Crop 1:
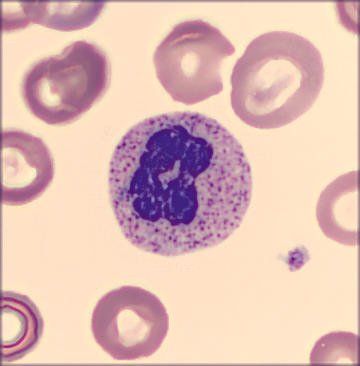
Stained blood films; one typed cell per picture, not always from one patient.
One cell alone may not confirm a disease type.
Neutrophil.
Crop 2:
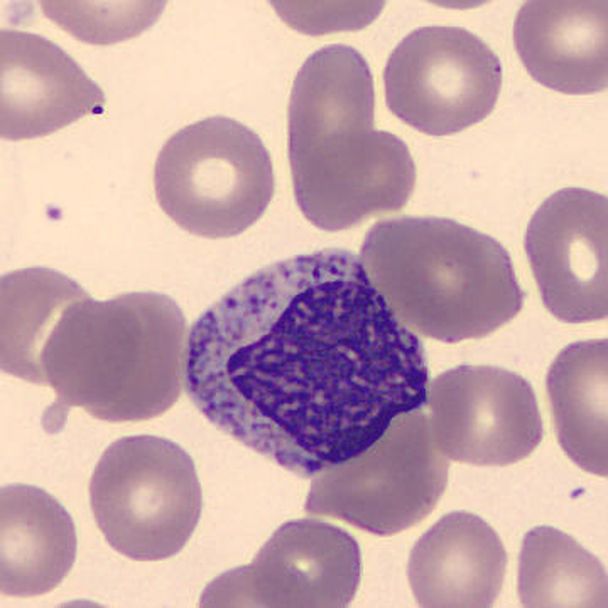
Myelocyte.
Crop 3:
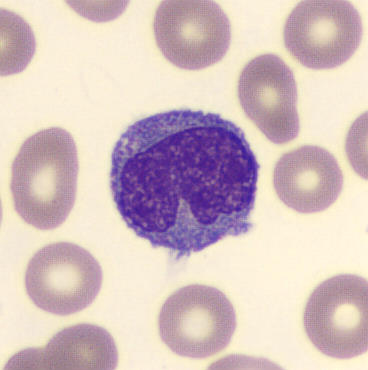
Monocyte.
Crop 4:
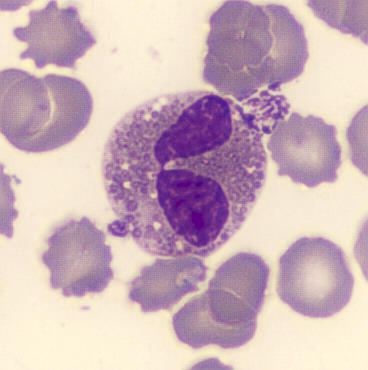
Eosinophil.